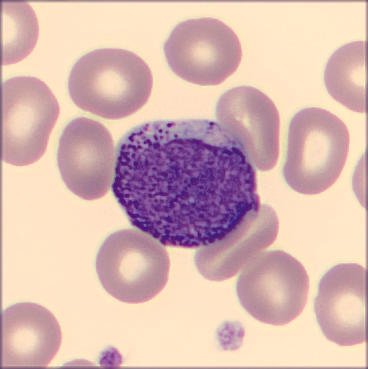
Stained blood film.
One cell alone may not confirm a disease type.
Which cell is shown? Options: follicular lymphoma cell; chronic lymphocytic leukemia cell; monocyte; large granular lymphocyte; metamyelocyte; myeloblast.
The cell is a myeloblast.